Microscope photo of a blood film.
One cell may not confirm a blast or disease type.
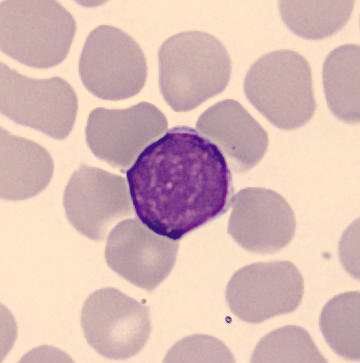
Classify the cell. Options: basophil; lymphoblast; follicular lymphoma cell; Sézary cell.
This is a follicular lymphoma cell.